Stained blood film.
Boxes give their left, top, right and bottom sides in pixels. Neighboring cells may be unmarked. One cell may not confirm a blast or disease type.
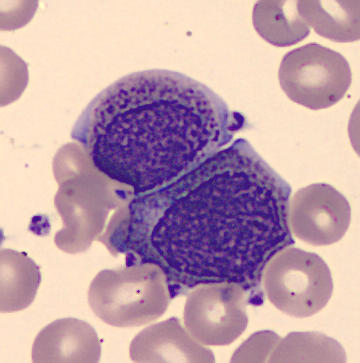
Myelocyte: left=70, top=67, right=238, bottom=191
Myelocyte: left=106, top=141, right=297, bottom=303